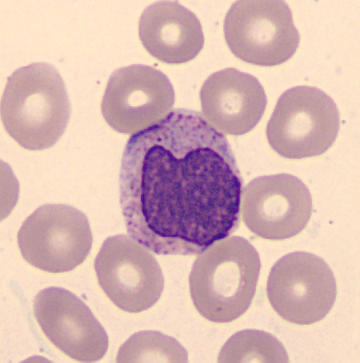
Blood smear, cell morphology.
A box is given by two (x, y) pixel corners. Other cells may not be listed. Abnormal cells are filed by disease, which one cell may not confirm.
(115, 109)-(243, 256): myelocyte